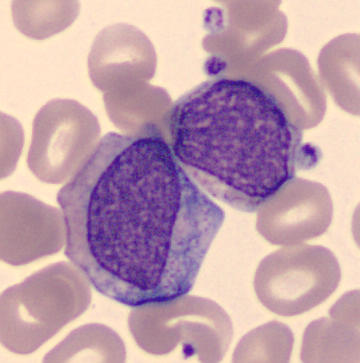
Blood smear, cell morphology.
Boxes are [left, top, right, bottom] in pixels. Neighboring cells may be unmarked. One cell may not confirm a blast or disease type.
Myelocyte: [56, 123, 222, 308]
Myelocyte: [167, 76, 298, 211]